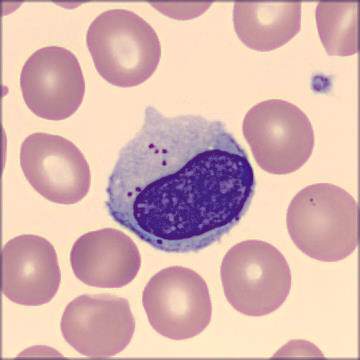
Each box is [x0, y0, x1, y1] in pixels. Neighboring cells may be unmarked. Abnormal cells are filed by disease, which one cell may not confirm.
Peripheral blood smear.
[105, 111, 256, 255]: large granular lymphocyte